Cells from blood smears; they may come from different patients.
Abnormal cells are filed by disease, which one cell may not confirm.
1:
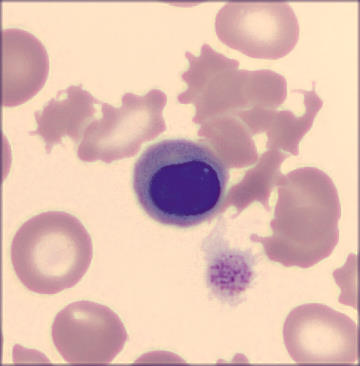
Erythroblast.
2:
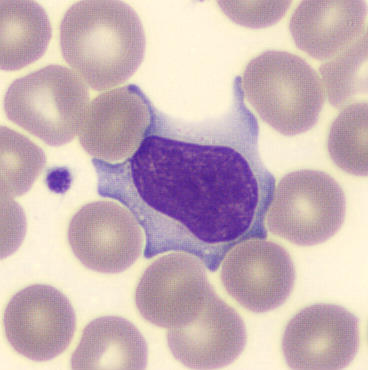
Hyperbasophilic/activated lymphocyte.